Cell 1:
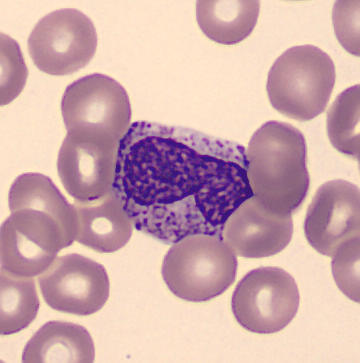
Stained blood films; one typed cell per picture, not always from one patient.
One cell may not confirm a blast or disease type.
Metamyelocyte.
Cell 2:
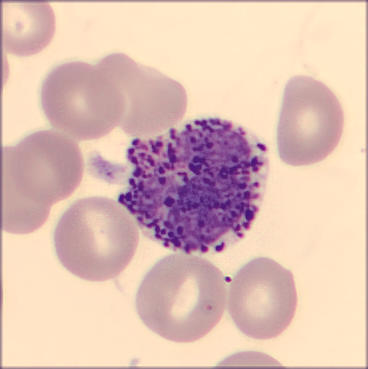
Basophil.